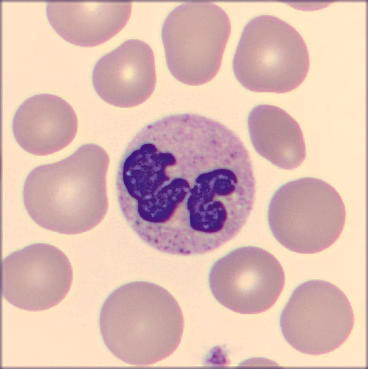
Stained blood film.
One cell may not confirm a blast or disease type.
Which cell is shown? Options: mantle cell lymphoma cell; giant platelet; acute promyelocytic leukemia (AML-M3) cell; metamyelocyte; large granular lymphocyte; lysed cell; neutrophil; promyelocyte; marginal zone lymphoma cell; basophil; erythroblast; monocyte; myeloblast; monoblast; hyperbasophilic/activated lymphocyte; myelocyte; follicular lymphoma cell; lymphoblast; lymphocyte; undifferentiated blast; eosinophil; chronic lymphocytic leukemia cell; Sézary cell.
Neutrophil.